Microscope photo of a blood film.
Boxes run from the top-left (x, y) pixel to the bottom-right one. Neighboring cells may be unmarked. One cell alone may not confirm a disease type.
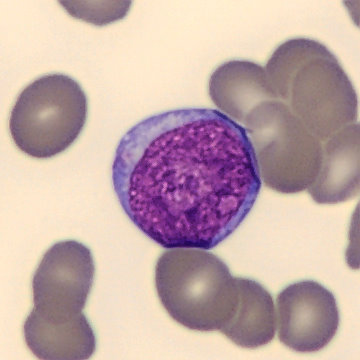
Undifferentiated blast: (108, 103) to (264, 252)